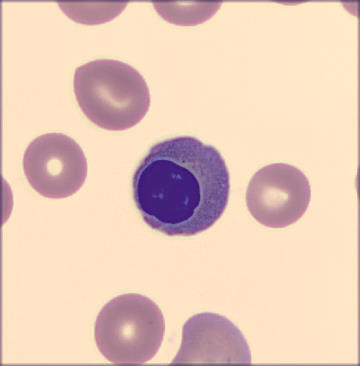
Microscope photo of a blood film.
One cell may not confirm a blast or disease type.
Erythroblast.